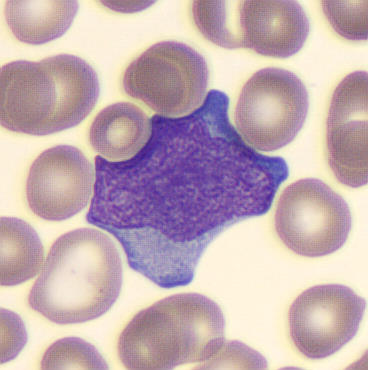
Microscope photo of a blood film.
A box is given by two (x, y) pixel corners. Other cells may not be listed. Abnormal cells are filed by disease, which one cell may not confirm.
(86, 88)-(290, 291): myeloblast